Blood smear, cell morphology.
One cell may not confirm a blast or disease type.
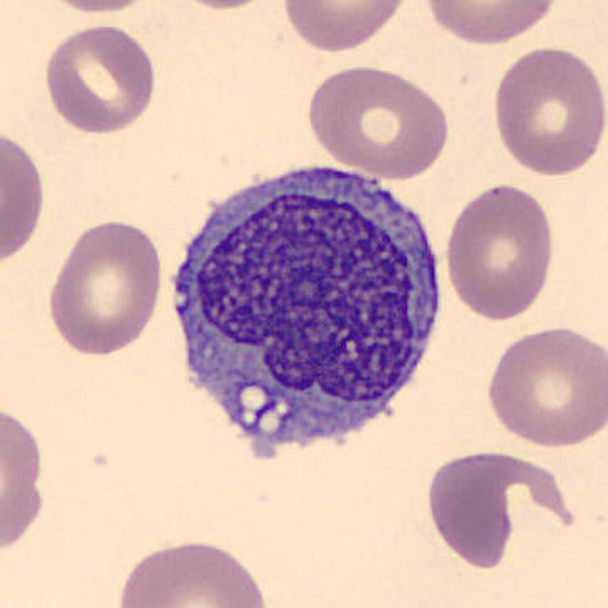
The cell is a monoblast.